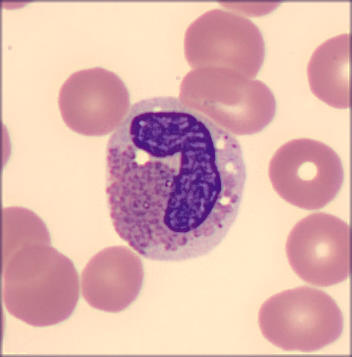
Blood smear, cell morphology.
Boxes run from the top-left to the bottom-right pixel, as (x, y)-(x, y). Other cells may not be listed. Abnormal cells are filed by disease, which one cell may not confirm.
(101, 94)-(246, 263): eosinophil